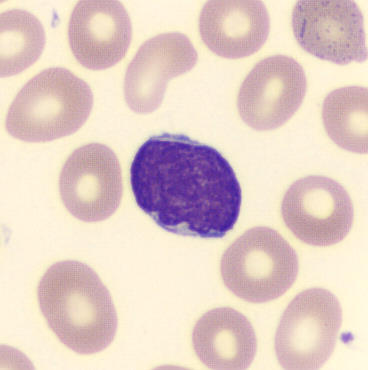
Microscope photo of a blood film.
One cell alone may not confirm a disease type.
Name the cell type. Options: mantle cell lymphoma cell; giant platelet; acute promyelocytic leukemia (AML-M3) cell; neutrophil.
The cell is a mantle cell lymphoma cell.